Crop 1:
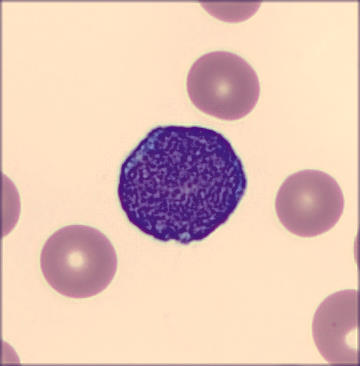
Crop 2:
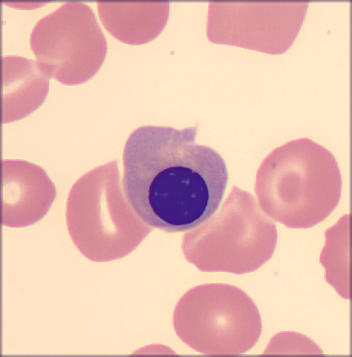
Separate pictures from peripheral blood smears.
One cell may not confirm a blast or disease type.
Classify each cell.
Crop 1: lymphoblast
Crop 2: erythroblast